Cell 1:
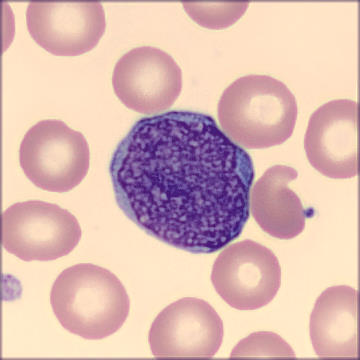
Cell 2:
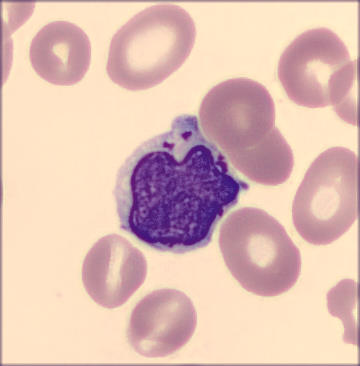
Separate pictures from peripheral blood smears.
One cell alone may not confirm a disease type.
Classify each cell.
Cell 1: undifferentiated blast
Cell 2: large granular lymphocyte